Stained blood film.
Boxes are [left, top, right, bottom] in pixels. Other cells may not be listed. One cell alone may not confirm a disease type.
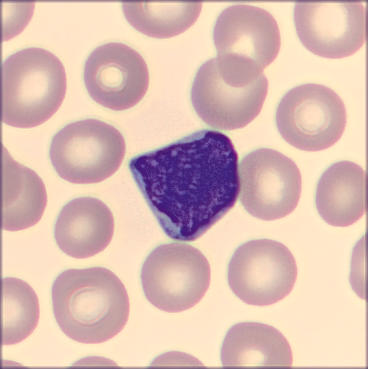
Chronic lymphocytic leukemia cell: [129, 126, 241, 241]